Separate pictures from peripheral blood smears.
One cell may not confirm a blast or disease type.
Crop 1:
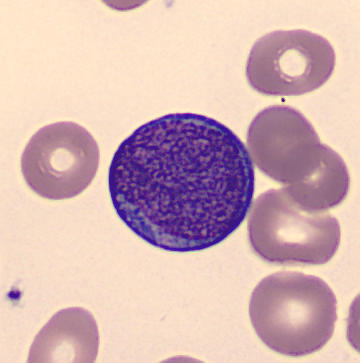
Monoblast.
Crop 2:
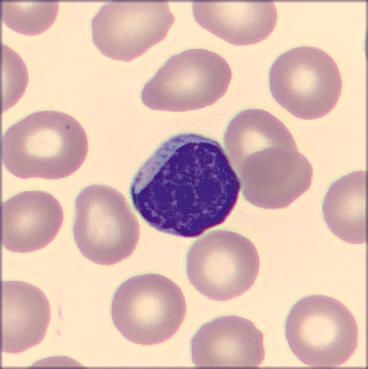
Chronic lymphocytic leukemia cell.
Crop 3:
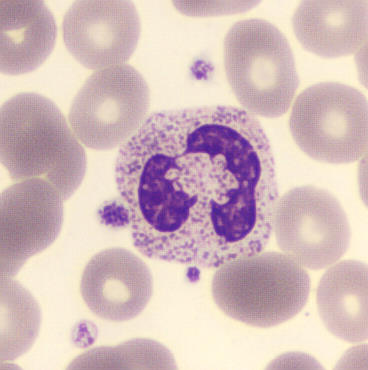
Neutrophil.